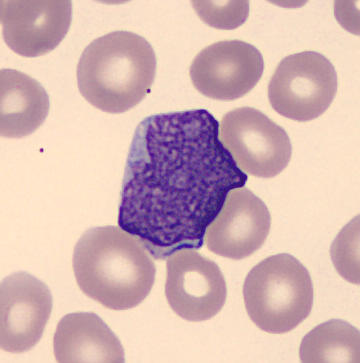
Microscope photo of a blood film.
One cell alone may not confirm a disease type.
Myeloblast.